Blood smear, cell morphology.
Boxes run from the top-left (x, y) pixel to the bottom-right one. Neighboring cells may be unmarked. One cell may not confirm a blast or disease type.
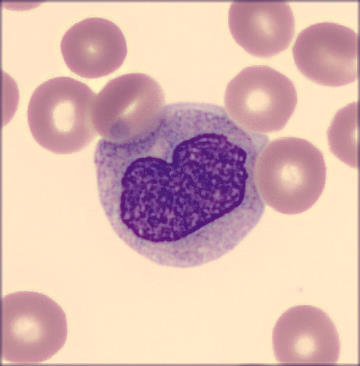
Metamyelocyte: (93, 101) to (267, 270)